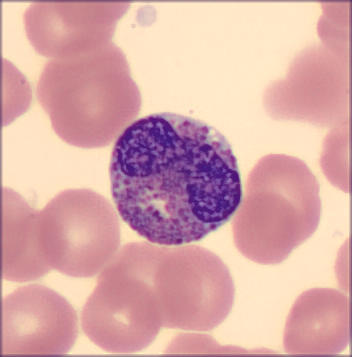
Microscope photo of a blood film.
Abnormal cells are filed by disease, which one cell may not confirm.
Eosinophil.